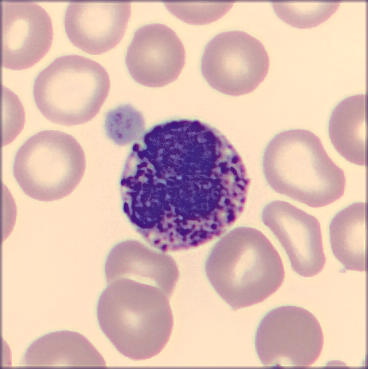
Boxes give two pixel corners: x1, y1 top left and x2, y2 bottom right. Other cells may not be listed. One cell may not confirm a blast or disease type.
Peripheral blood smear.
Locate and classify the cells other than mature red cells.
Basophil: x1=118 y1=114 x2=249 y2=253